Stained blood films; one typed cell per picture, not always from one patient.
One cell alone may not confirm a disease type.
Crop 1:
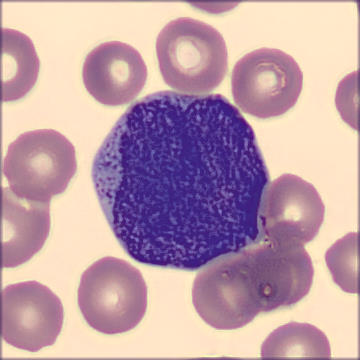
Acute promyelocytic leukemia (AML-M3) cell.
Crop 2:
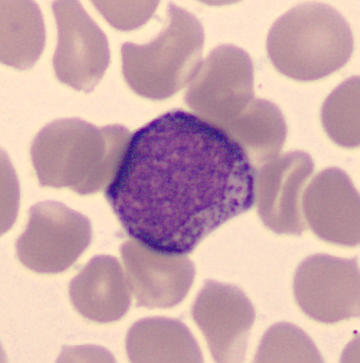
Myelocyte.
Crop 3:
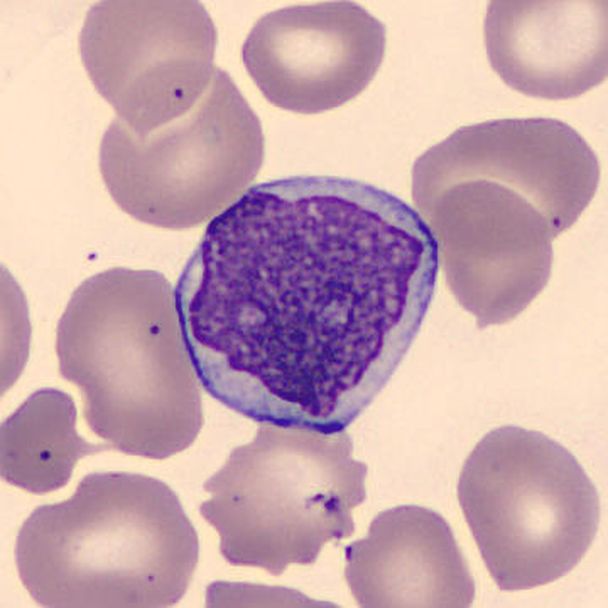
Myeloblast.